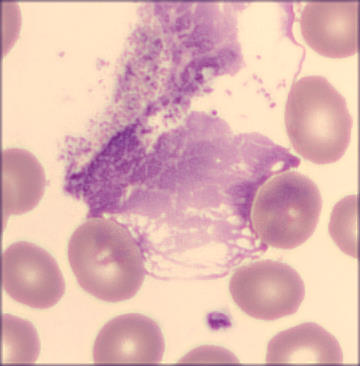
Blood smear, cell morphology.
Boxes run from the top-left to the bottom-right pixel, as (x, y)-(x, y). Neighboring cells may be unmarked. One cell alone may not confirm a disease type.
Lysed cell: (70, 0)-(269, 247)